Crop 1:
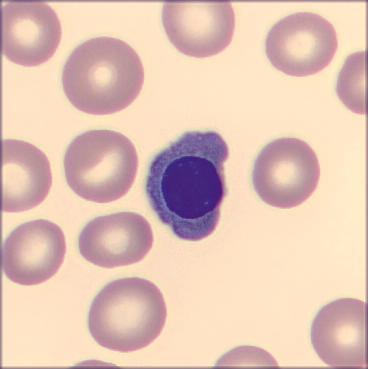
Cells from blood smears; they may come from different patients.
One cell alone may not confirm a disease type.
Erythroblast.
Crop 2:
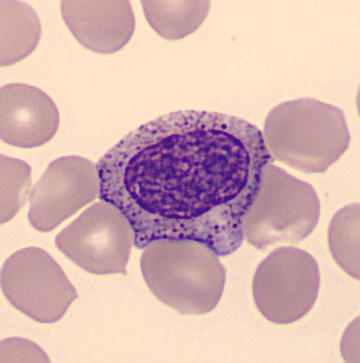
Myelocyte.
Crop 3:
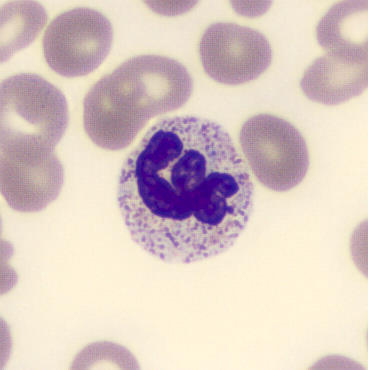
Neutrophil.